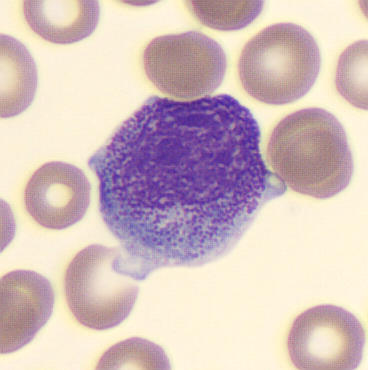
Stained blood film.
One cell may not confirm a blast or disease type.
Promyelocyte.